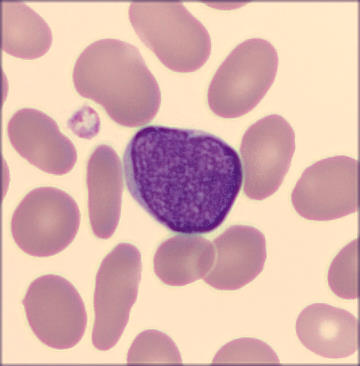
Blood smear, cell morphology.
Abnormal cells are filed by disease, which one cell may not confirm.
Lymphoblast.